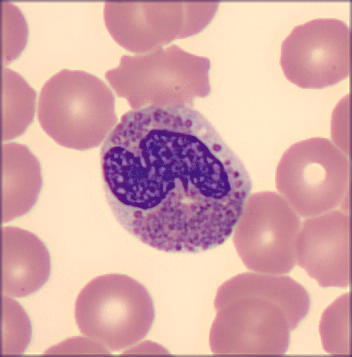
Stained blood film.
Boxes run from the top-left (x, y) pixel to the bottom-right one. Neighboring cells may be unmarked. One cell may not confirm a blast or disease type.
Eosinophil: (99, 100) to (251, 254)